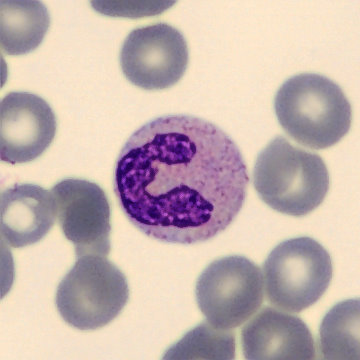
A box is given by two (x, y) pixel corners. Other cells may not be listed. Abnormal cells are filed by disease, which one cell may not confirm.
Microscope photo of a blood film.
(111, 112)-(251, 247): neutrophil